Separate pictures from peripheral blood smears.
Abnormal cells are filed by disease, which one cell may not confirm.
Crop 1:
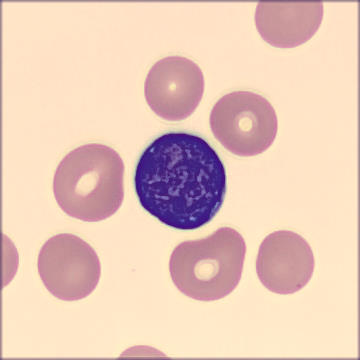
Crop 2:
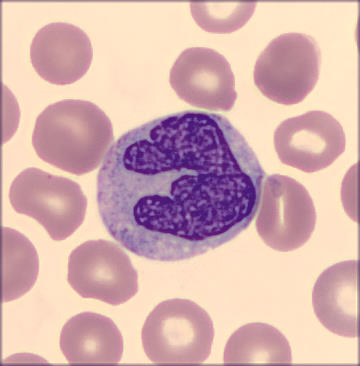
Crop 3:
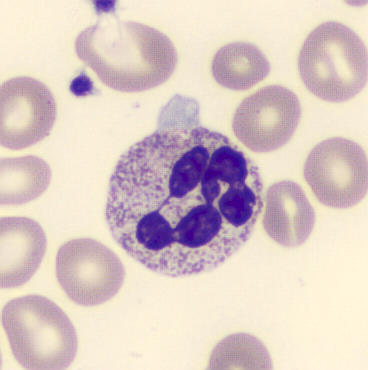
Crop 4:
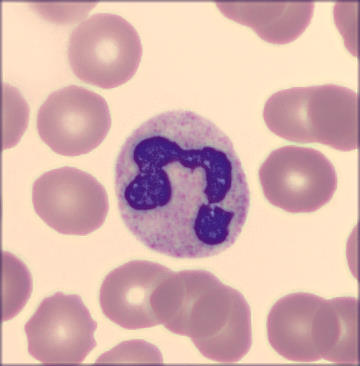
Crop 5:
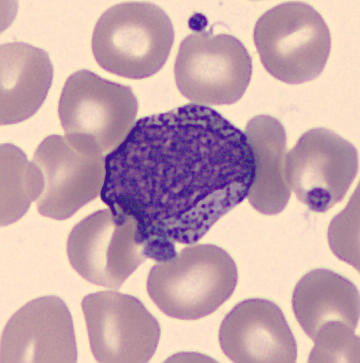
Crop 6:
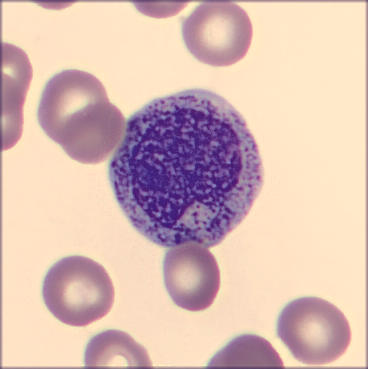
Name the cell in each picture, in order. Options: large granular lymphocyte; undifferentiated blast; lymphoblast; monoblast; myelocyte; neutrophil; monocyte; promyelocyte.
Crop 1: lymphoblast
Crop 2: monocyte
Crop 3: neutrophil
Crop 4: neutrophil
Crop 5: promyelocyte
Crop 6: myelocyte